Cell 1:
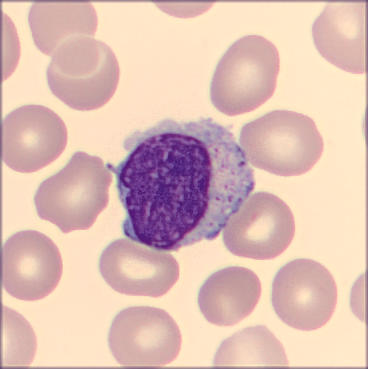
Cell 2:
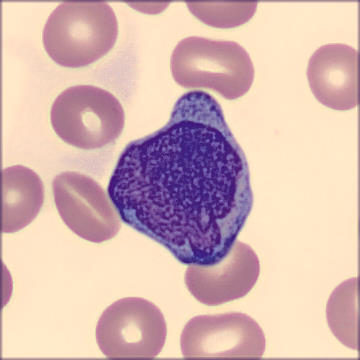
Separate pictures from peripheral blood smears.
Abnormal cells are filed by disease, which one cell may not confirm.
Cell 1: large granular lymphocyte
Cell 2: acute promyelocytic leukemia (AML-M3) cell